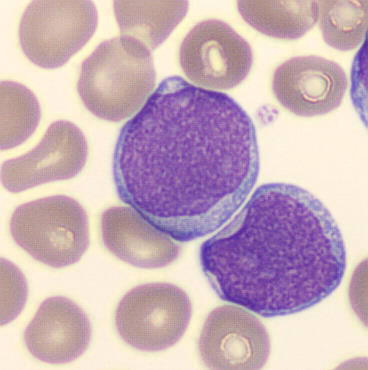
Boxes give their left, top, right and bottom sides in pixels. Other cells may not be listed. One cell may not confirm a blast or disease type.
Blood smear, cell morphology.
Monoblast: left=109, top=75, right=262, bottom=241
Monoblast: left=209, top=179, right=337, bottom=309
Monoblast: left=348, top=11, right=368, bottom=153
3 cells are marked: monoblast (3).